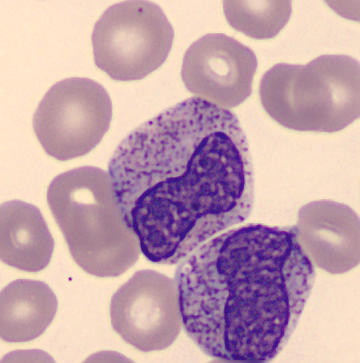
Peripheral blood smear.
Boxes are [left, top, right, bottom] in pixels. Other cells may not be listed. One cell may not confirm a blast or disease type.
[108, 97, 256, 267]: metamyelocyte
[173, 222, 314, 363]: metamyelocyte